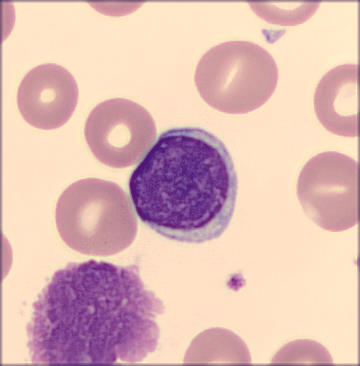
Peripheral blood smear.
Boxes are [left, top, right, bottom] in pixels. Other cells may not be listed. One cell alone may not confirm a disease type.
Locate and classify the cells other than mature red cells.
Lysed cell: [22, 257, 143, 366]
Chronic lymphocytic leukemia cell: [127, 124, 239, 245]